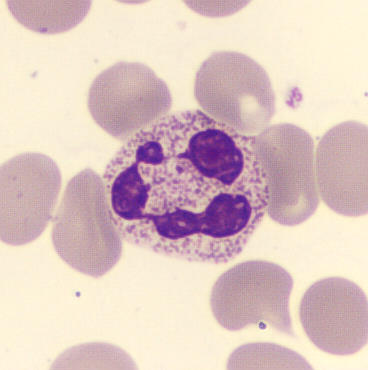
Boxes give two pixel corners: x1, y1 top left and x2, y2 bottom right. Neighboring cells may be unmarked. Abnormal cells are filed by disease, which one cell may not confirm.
Peripheral blood smear.
x1=102 y1=107 x2=267 y2=266: neutrophil